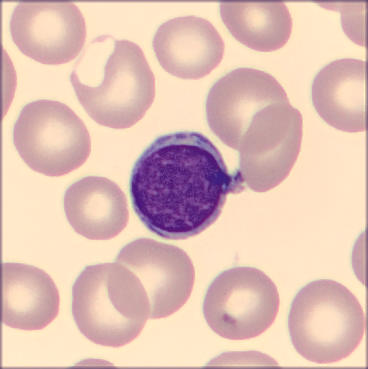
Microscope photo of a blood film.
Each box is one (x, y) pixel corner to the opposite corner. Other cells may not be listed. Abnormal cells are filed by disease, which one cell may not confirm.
Lymphocyte: (128, 128) to (229, 241)